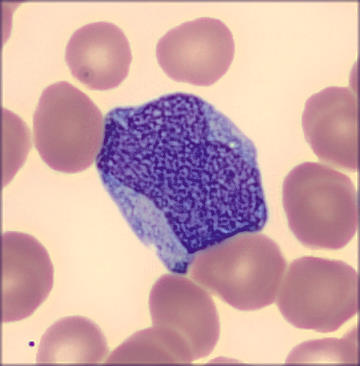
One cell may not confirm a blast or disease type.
Peripheral blood smear.
Myeloblast.